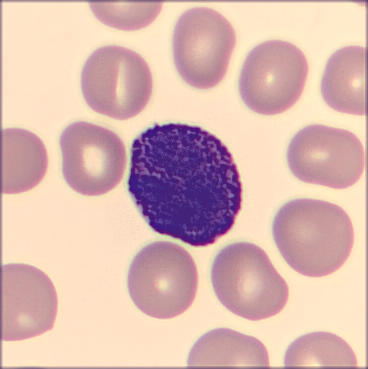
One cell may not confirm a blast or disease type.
Peripheral blood smear.
Basophil.